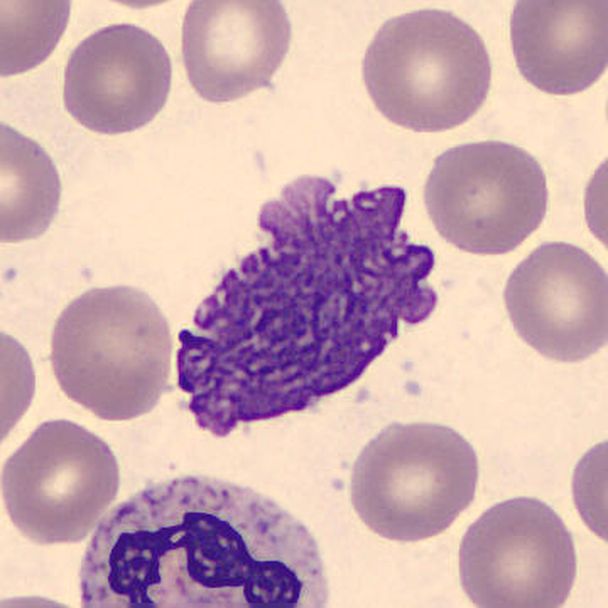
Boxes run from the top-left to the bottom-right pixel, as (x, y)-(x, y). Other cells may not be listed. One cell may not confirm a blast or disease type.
Peripheral blood smear.
(174, 176)-(437, 432): lysed cell